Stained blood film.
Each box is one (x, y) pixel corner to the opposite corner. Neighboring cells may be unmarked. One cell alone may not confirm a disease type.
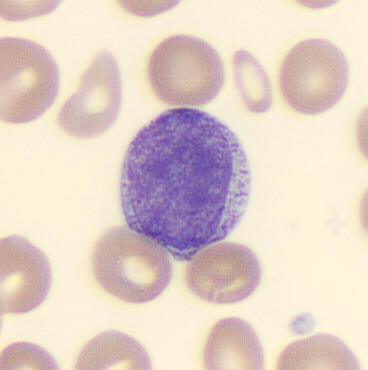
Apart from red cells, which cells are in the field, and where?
Myeloblast: (115, 104) to (255, 261)